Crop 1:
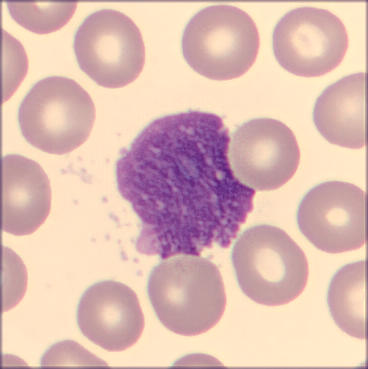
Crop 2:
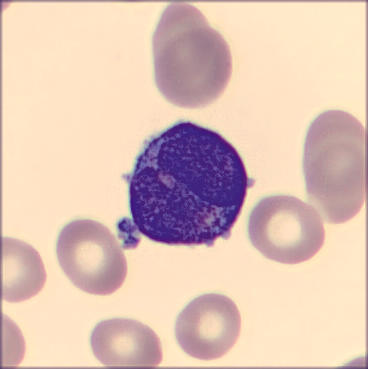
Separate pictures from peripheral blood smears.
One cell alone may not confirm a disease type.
Crop 1: lysed cell
Crop 2: acute promyelocytic leukemia (AML-M3) cell